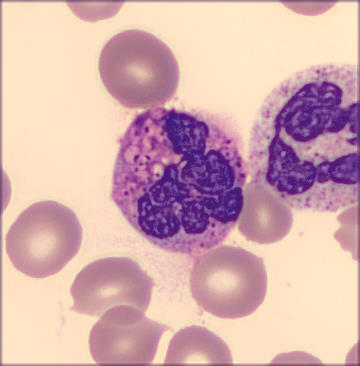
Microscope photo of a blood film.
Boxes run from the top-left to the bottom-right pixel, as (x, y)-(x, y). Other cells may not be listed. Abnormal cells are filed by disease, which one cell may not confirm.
Basophil: (109, 102)-(246, 259)
Neutrophil: (247, 50)-(351, 220)